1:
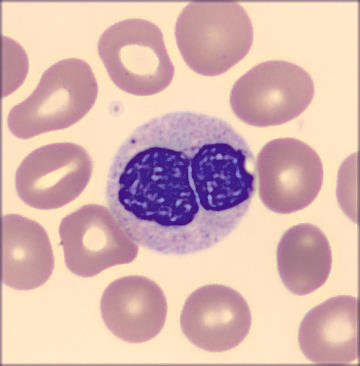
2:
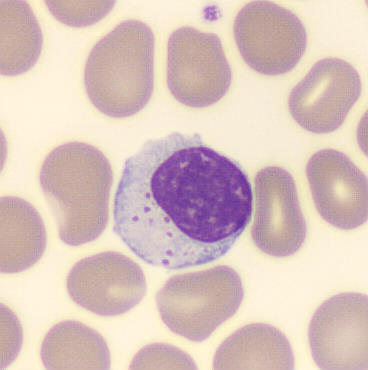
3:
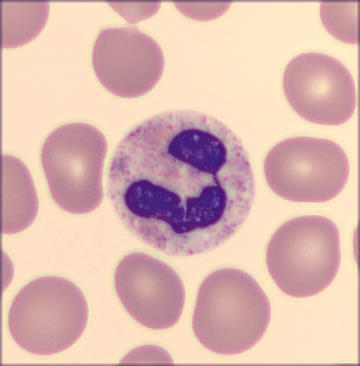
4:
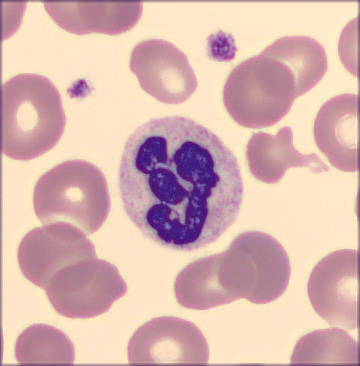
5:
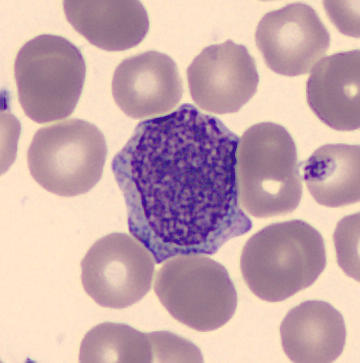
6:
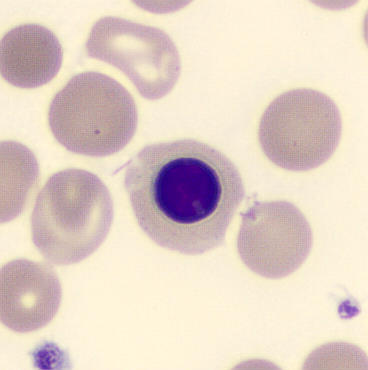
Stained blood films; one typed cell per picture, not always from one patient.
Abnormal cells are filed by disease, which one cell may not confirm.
1: neutrophil
2: large granular lymphocyte
3: neutrophil
4: neutrophil
5: myelocyte
6: erythroblast